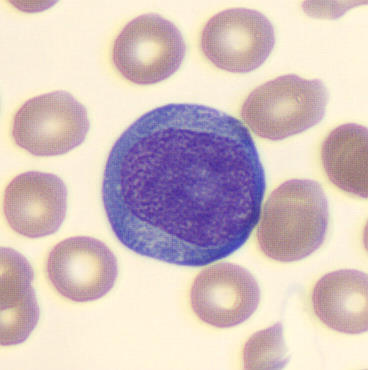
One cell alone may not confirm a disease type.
Stained blood film.
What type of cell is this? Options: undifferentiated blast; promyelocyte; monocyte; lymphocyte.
Undifferentiated blast.